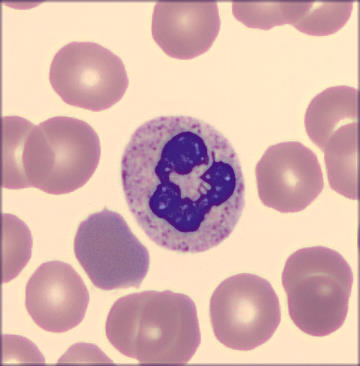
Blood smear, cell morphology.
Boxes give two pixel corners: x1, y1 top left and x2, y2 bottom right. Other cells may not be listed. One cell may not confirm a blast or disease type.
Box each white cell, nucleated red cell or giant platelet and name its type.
Neutrophil: x1=119 y1=113 x2=247 y2=255